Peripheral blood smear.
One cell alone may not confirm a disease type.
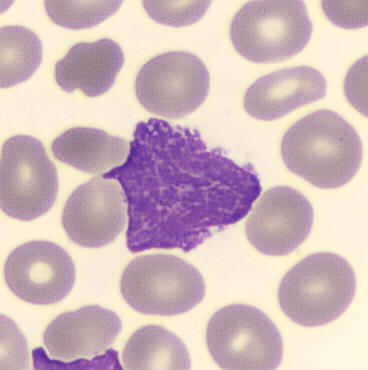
The cell is a lysed cell.